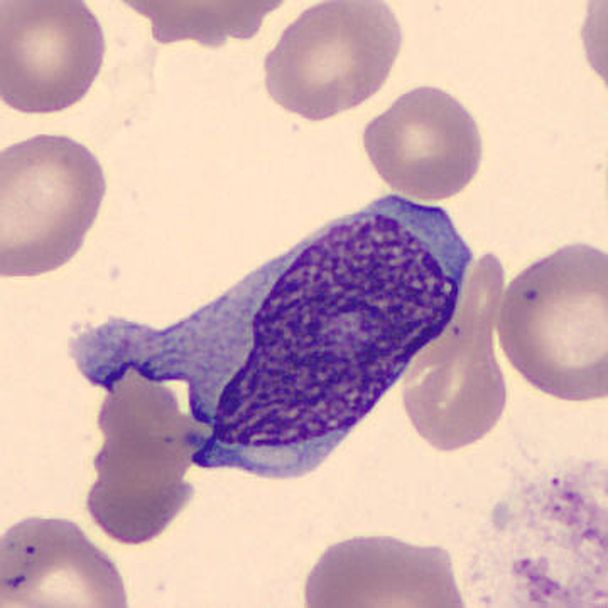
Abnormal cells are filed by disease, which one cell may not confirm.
Stained blood film.
Classified as a myeloblast.